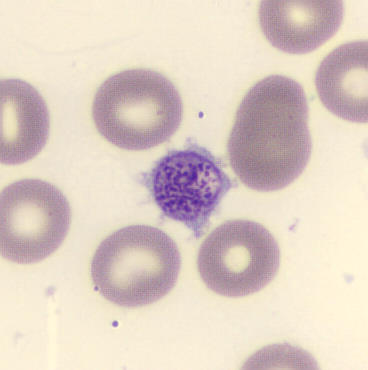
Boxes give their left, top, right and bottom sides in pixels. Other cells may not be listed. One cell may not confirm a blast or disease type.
Microscope photo of a blood film.
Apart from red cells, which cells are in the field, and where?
Giant platelet: left=147, top=144, right=230, bottom=234